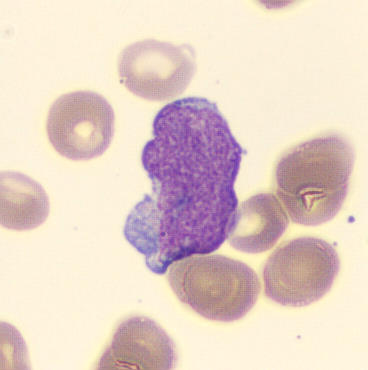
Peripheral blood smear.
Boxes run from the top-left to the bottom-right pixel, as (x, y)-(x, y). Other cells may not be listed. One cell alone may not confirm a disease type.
Acute promyelocytic leukemia (AML-M3) cell: (123, 94)-(246, 280)